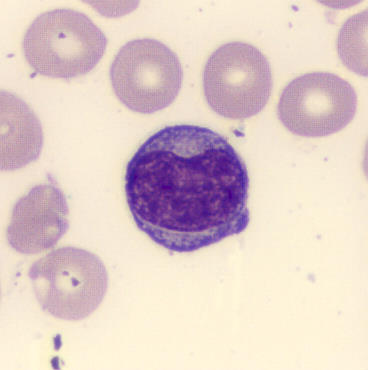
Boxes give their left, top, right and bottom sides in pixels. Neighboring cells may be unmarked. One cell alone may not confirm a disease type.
Blood smear, cell morphology.
Lymphoblast: left=122, top=121, right=253, bottom=257